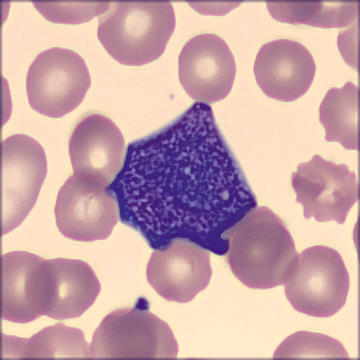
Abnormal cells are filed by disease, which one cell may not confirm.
Stained blood film.
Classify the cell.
The cell is a lymphoblast.